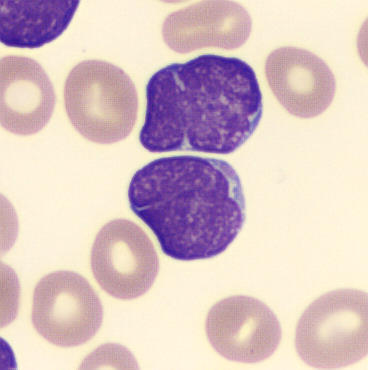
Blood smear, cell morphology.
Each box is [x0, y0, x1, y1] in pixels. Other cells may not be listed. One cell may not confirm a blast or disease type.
[128, 152, 248, 260]: mantle cell lymphoma cell
[140, 50, 265, 156]: mantle cell lymphoma cell